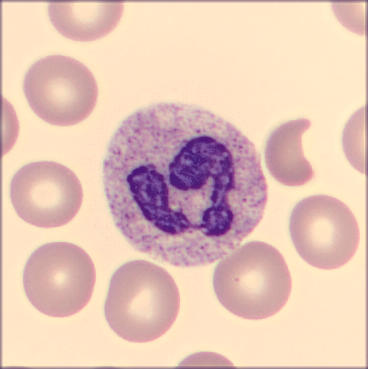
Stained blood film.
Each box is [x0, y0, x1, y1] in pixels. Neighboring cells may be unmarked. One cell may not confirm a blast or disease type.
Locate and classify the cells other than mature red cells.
Neutrophil: [100, 101, 268, 270]